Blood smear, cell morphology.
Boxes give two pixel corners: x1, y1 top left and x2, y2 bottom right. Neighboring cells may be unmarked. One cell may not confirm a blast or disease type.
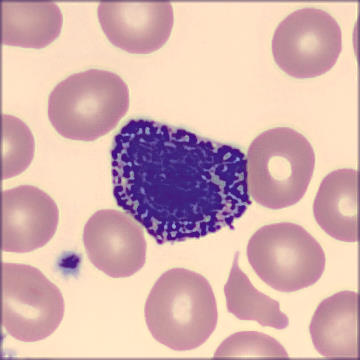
x1=108 y1=114 x2=248 y2=244: basophil